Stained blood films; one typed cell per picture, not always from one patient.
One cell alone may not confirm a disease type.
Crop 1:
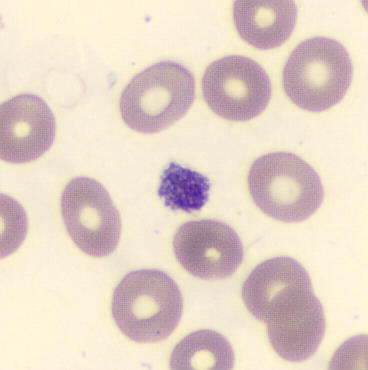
Giant platelet.
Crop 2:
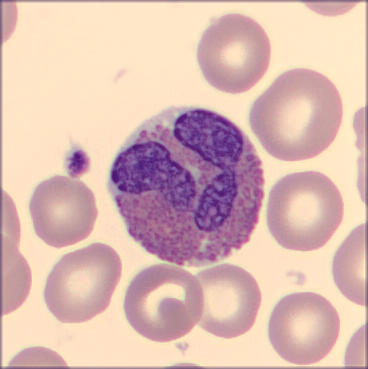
Eosinophil.